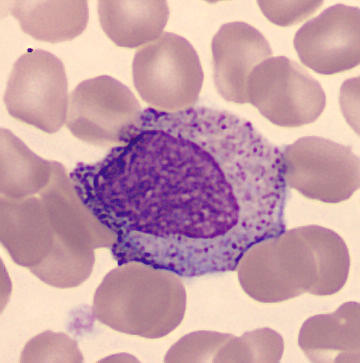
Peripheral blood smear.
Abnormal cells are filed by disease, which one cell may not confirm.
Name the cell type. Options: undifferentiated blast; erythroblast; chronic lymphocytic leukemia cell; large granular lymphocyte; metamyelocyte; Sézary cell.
Large granular lymphocyte.